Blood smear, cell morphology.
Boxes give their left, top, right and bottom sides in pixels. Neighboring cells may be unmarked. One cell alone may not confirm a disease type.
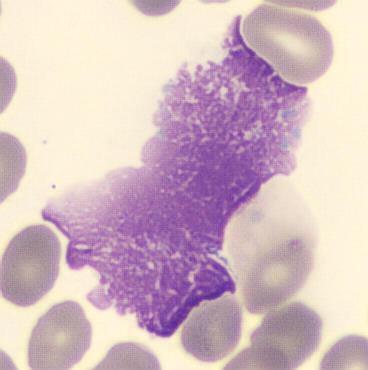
Lysed cell: left=74, top=50, right=314, bottom=330